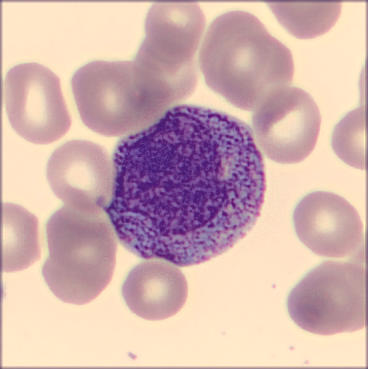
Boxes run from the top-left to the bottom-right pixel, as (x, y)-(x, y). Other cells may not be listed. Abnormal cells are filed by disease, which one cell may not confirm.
Peripheral blood smear.
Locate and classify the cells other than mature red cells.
Promyelocyte: (104, 104)-(268, 267)